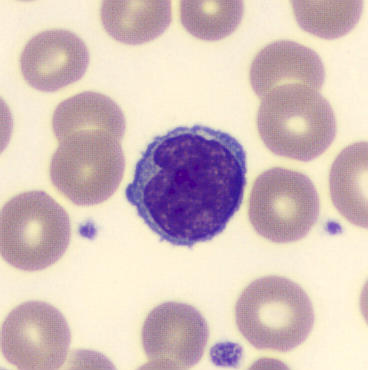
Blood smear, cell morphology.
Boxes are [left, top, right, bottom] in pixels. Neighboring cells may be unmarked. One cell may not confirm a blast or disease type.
[125, 121, 250, 249]: lymphocyte